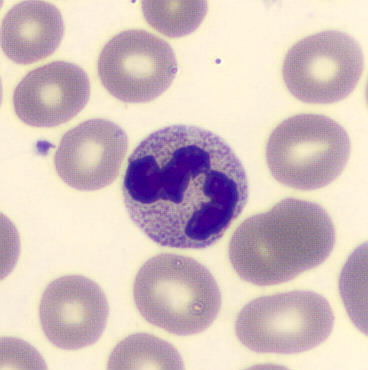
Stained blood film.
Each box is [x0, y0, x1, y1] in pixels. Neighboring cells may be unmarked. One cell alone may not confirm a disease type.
Neutrophil: [122, 121, 251, 252]